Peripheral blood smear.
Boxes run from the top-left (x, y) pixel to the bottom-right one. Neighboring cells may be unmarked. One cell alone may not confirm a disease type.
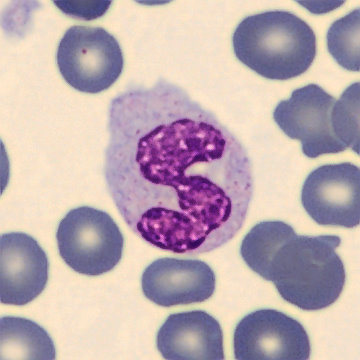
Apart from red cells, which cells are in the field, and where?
Neutrophil: (99, 80) to (255, 255)